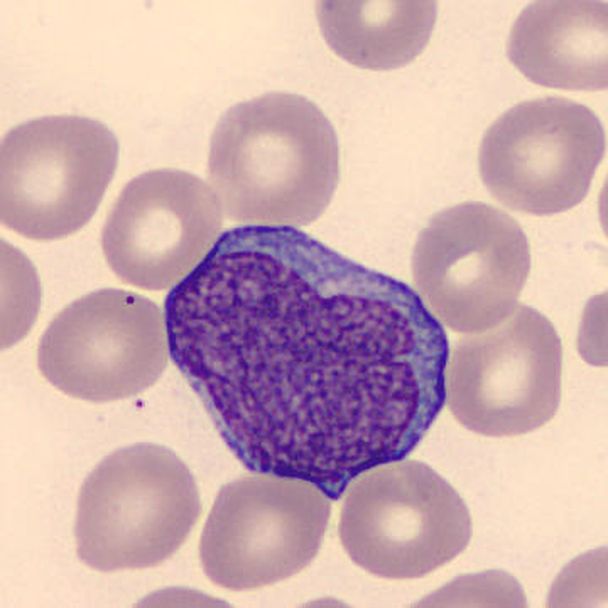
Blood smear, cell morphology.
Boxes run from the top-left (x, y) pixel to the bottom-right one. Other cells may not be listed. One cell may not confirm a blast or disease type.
(158, 218) to (452, 501): myeloblast